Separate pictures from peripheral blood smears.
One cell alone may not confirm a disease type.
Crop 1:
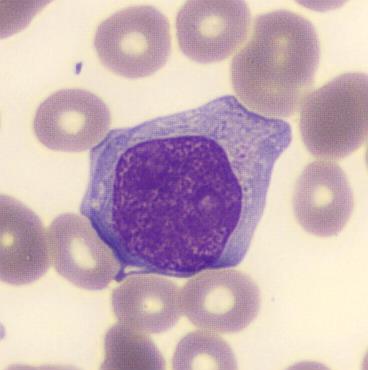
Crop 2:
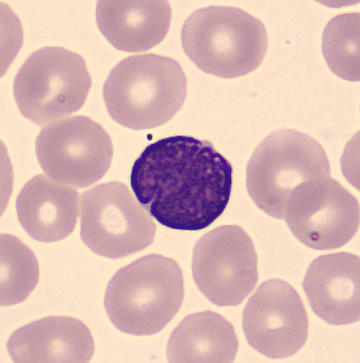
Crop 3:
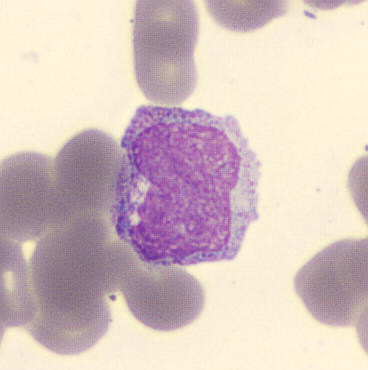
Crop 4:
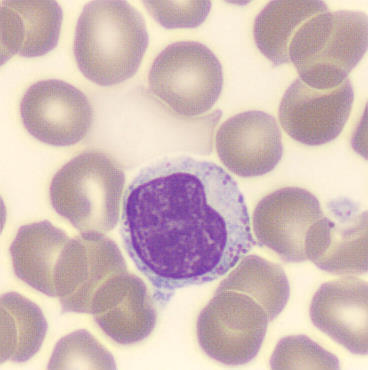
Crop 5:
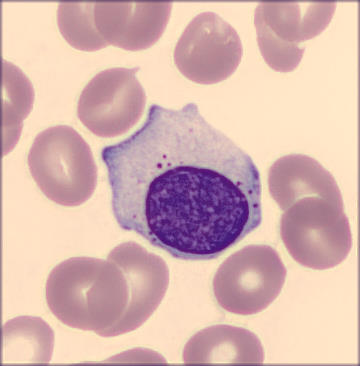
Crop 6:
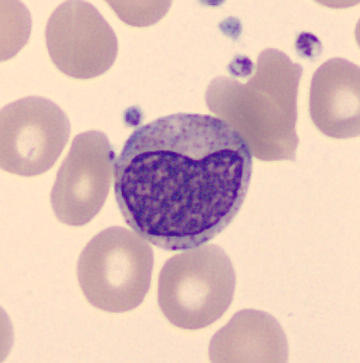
Crop 1: hyperbasophilic/activated lymphocyte
Crop 2: follicular lymphoma cell
Crop 3: monoblast
Crop 4: large granular lymphocyte
Crop 5: large granular lymphocyte
Crop 6: myelocyte